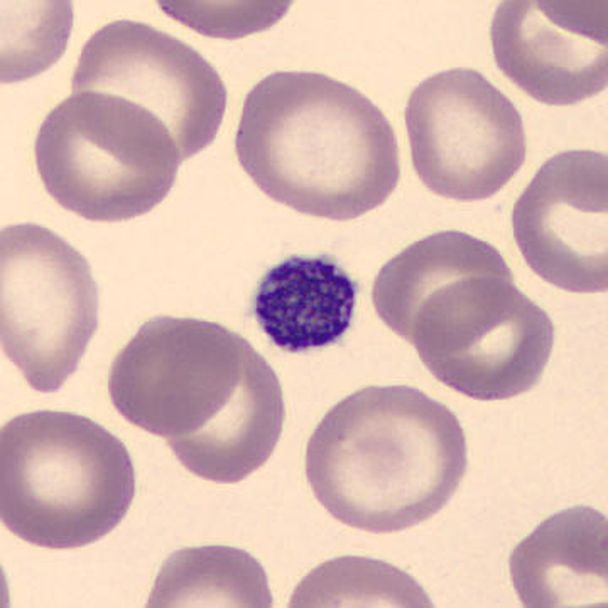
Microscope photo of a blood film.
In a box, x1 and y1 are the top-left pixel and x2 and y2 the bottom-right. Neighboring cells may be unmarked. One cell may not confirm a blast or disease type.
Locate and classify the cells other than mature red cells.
Giant platelet: x1=252 y1=253 x2=356 y2=369